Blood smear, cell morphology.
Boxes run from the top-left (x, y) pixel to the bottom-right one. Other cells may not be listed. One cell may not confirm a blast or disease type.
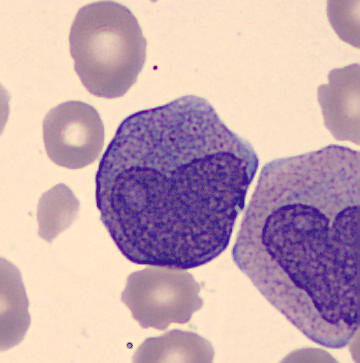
(92, 96) to (258, 272): acute promyelocytic leukemia (AML-M3) cell
(236, 115) to (359, 351): neutrophil